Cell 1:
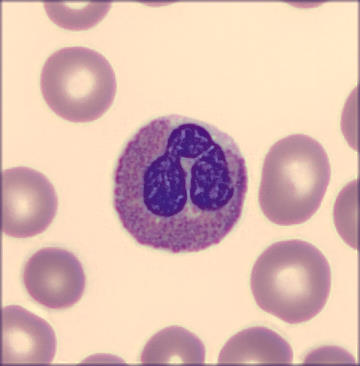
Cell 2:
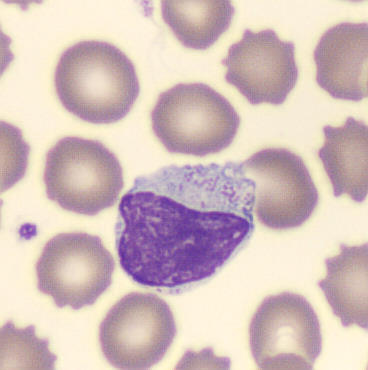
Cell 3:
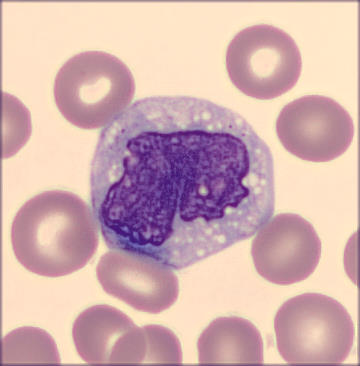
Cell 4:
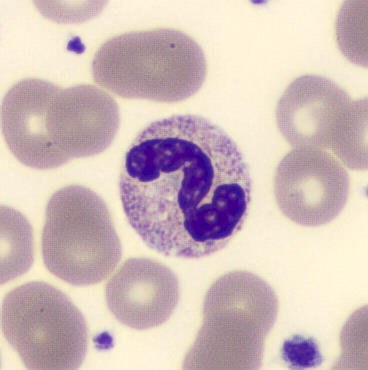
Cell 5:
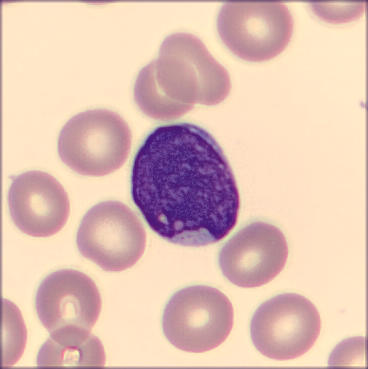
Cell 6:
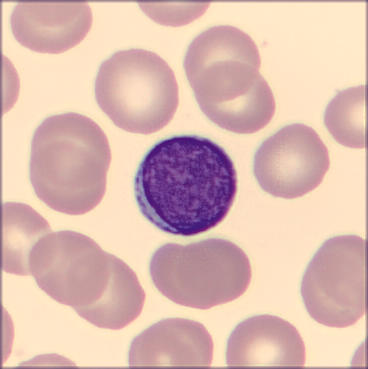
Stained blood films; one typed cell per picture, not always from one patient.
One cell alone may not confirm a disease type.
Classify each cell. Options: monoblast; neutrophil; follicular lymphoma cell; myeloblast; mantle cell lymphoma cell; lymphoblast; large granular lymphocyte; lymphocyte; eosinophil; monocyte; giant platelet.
Cell 1: eosinophil
Cell 2: large granular lymphocyte
Cell 3: monocyte
Cell 4: neutrophil
Cell 5: lymphoblast
Cell 6: lymphocyte